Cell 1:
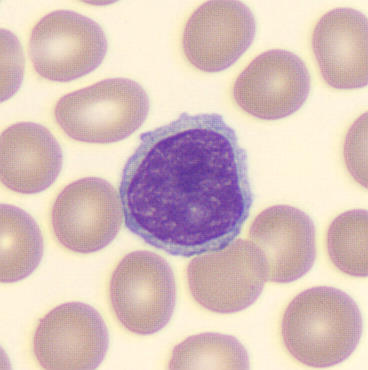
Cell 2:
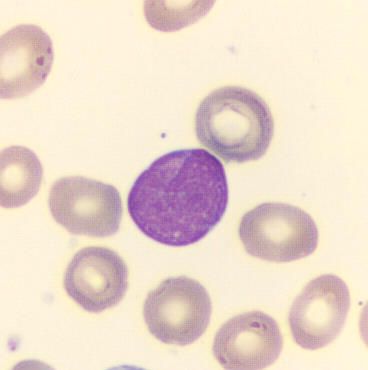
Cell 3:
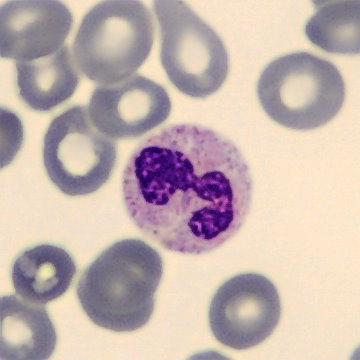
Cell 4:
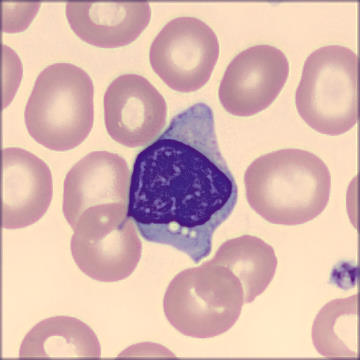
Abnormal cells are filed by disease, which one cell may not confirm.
Separate pictures from peripheral blood smears.
Cell 1: mantle cell lymphoma cell
Cell 2: lymphoblast
Cell 3: neutrophil
Cell 4: large granular lymphocyte